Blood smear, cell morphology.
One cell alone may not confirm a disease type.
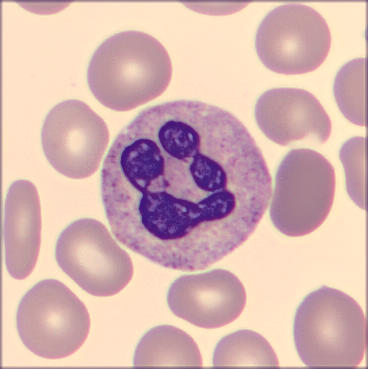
Neutrophil.